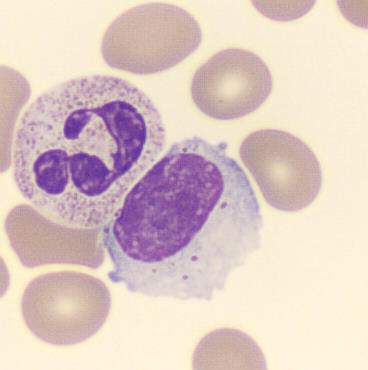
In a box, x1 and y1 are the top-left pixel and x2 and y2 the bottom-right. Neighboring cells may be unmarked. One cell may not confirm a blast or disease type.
Peripheral blood smear.
Large granular lymphocyte: x1=102 y1=134 x2=262 y2=303